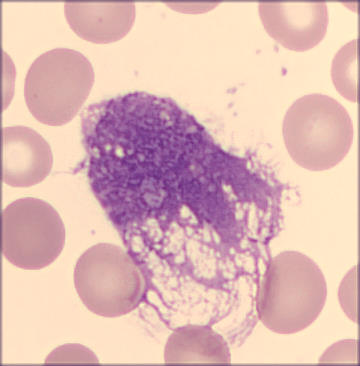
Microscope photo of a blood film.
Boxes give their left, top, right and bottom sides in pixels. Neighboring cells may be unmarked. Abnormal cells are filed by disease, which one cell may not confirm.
left=83, top=87, right=285, bottom=359: lysed cell